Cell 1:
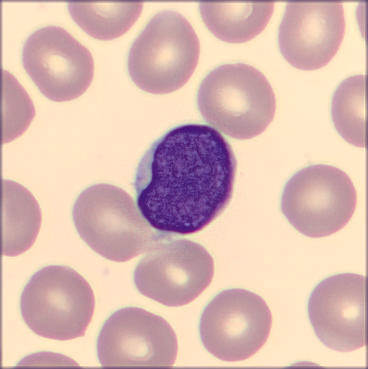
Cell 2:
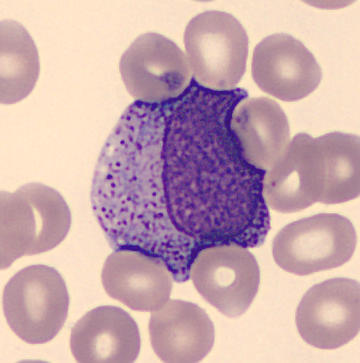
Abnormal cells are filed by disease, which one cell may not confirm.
Cells from blood smears; they may come from different patients.
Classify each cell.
Cell 1: follicular lymphoma cell
Cell 2: promyelocyte